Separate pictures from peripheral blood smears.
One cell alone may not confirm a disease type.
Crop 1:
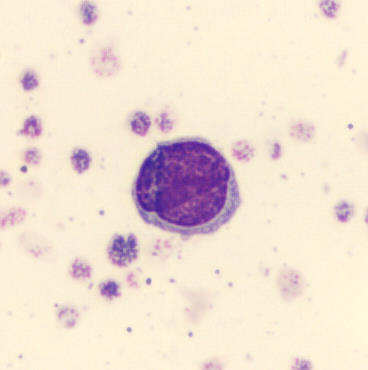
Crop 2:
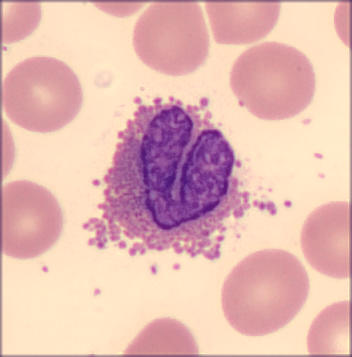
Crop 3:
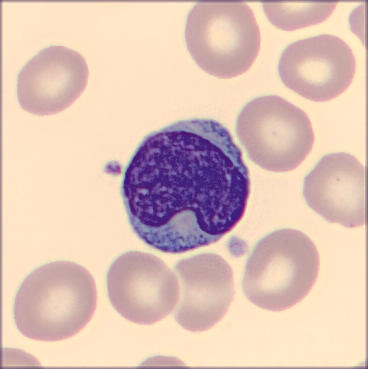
Crop 1: Sézary cell
Crop 2: eosinophil
Crop 3: chronic lymphocytic leukemia cell